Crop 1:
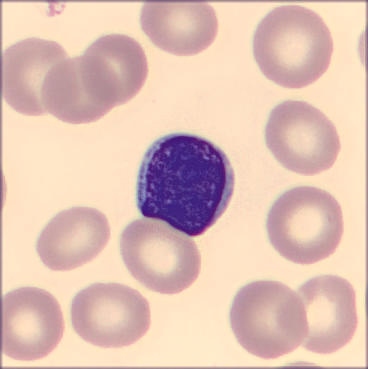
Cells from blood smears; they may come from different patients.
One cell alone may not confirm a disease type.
Chronic lymphocytic leukemia cell.
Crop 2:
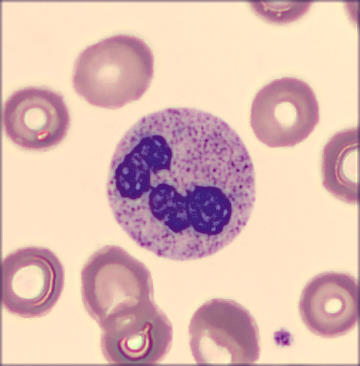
Neutrophil.